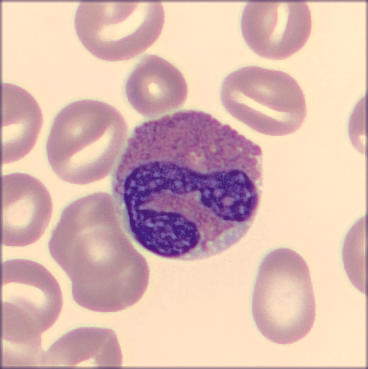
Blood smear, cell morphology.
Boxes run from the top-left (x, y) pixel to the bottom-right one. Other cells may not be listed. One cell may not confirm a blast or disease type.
Eosinophil: (110, 108) to (265, 263)